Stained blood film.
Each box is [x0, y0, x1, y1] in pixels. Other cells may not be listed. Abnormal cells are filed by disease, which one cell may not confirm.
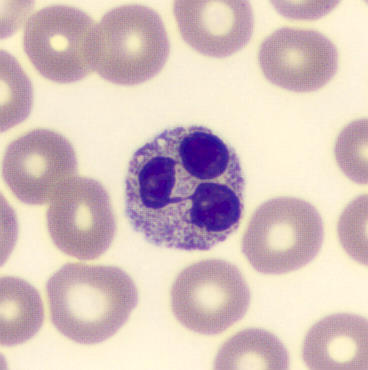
Neutrophil: [121, 121, 248, 253]